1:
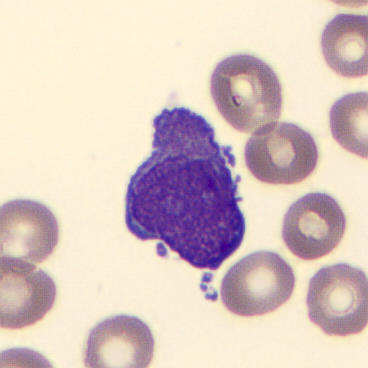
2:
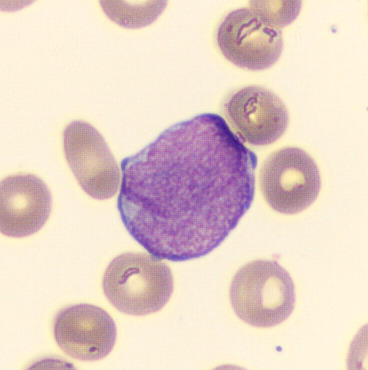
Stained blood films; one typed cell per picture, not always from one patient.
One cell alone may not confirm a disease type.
1: acute promyelocytic leukemia (AML-M3) cell
2: acute promyelocytic leukemia (AML-M3) cell